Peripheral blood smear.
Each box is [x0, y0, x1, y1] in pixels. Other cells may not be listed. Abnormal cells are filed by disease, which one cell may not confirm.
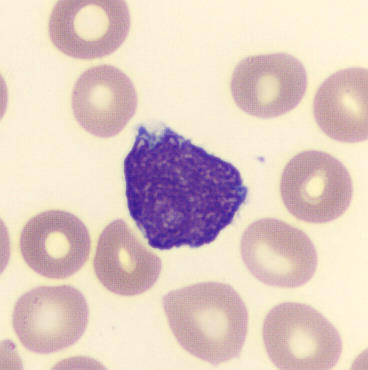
[121, 122, 249, 252]: mantle cell lymphoma cell